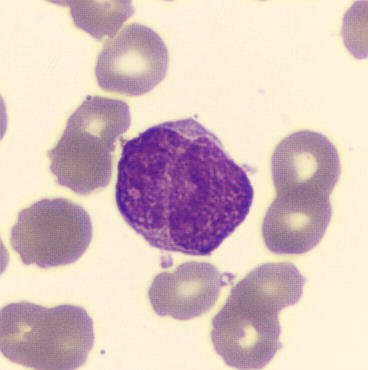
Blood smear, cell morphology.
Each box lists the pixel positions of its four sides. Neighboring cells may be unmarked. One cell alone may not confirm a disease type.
left=111, top=116, right=255, bottom=260: acute promyelocytic leukemia (AML-M3) cell